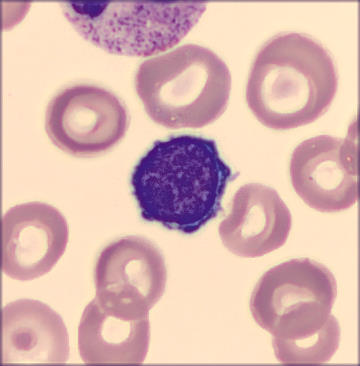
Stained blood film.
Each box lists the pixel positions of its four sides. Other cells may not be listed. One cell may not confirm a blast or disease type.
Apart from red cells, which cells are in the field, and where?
Lymphocyte: left=129, top=132, right=232, bottom=235